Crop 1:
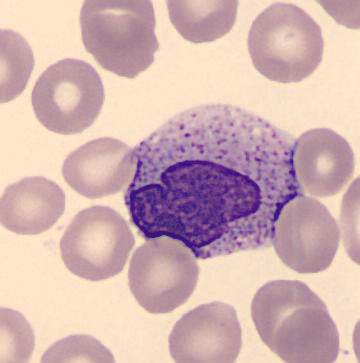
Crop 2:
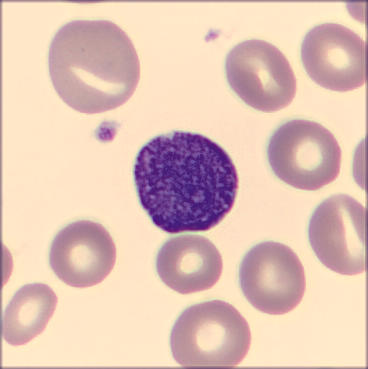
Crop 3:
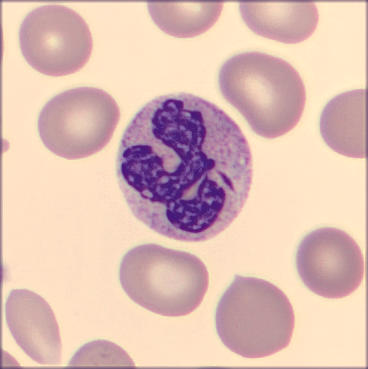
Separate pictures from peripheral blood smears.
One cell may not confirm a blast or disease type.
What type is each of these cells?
Crop 1: metamyelocyte
Crop 2: lymphoblast
Crop 3: neutrophil